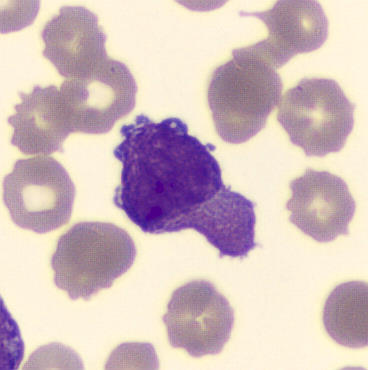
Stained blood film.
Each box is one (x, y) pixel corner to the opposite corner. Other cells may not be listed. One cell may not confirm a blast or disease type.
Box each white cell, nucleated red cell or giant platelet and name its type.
Acute promyelocytic leukemia (AML-M3) cell: (112, 112) to (228, 240)